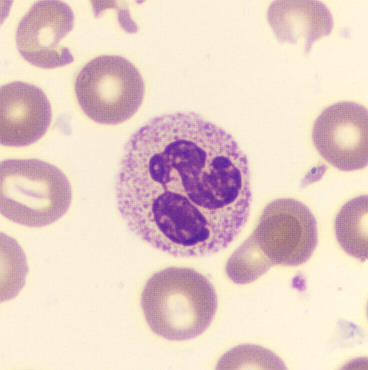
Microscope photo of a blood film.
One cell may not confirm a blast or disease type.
Cell type: neutrophil.